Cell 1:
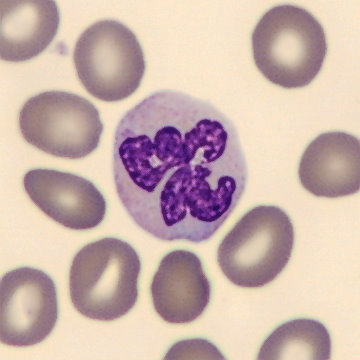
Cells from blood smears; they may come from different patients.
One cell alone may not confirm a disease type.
Neutrophil.
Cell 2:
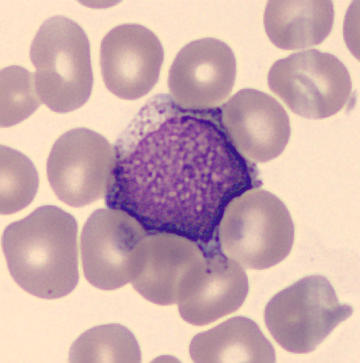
Myelocyte.